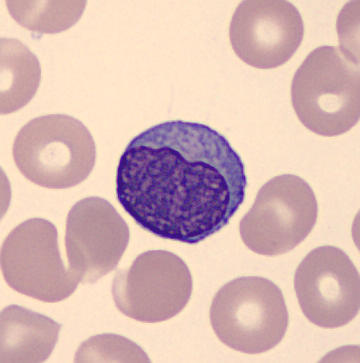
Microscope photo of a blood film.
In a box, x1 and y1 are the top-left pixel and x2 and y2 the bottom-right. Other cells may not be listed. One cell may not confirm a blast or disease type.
x1=114 y1=116 x2=248 y2=245: hyperbasophilic/activated lymphocyte